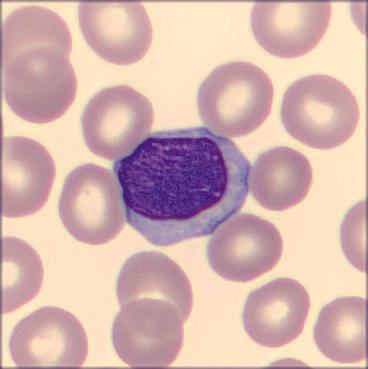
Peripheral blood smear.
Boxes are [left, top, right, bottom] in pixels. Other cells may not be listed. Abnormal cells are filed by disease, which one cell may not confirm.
Lymphocyte: [110, 124, 250, 247]